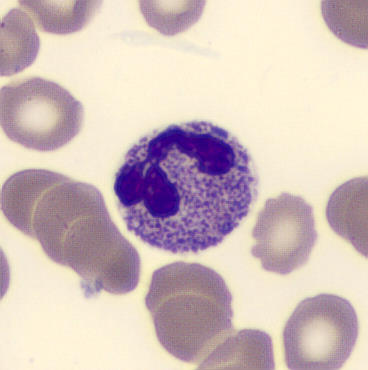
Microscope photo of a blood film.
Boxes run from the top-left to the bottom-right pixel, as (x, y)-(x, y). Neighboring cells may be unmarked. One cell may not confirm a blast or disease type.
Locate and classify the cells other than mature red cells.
Neutrophil: (112, 116)-(262, 258)